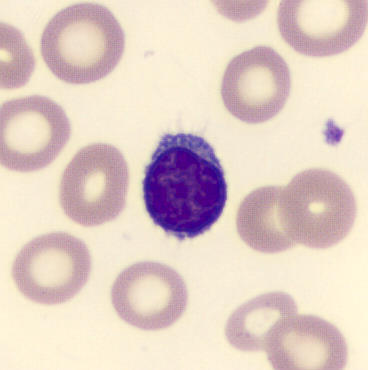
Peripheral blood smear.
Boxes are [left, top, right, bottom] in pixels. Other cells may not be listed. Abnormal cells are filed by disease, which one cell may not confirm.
[140, 128, 229, 241]: lymphocyte